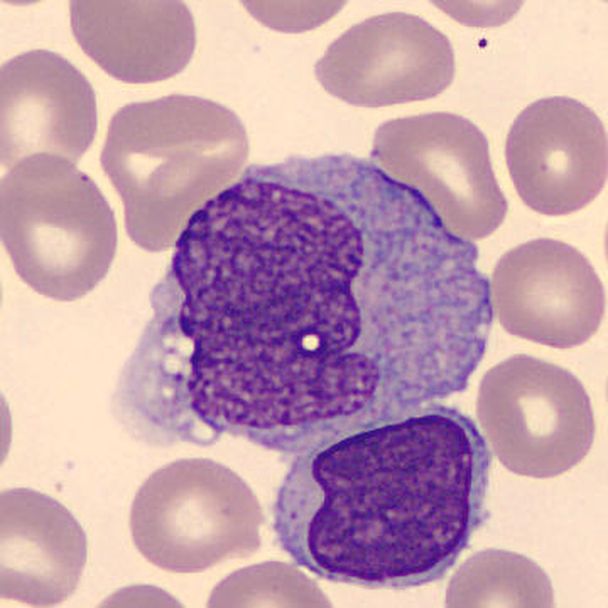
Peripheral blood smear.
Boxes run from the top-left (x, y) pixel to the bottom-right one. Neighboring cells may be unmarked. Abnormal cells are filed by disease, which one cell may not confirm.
(125, 147) to (491, 456): monocyte